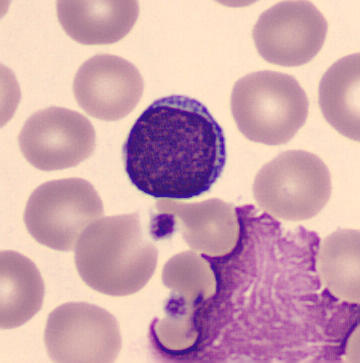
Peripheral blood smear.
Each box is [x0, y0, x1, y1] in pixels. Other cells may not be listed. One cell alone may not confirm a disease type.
Chronic lymphocytic leukemia cell: [122, 92, 227, 205]